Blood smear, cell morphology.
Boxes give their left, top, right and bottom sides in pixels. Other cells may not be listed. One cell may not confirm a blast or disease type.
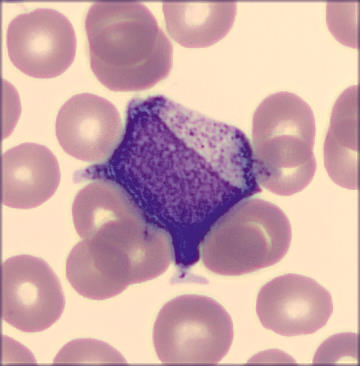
left=103, top=93, right=258, bottom=264: myelocyte